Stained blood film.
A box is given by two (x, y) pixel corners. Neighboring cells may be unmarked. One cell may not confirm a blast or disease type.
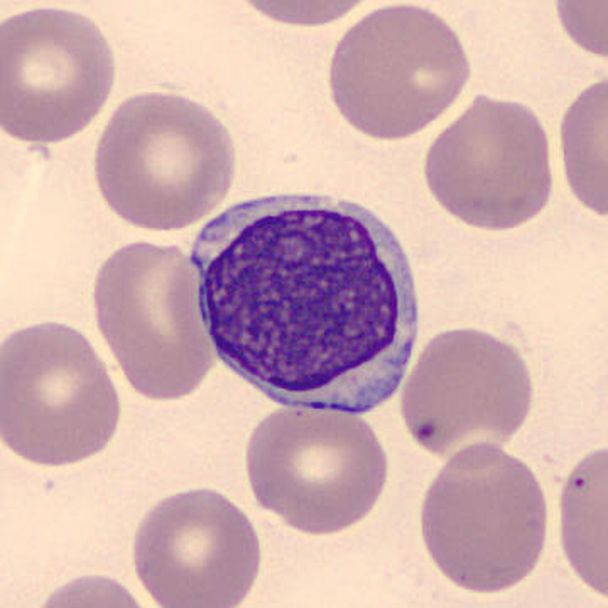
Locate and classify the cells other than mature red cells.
Marginal zone lymphoma cell: (189, 190)-(420, 414)